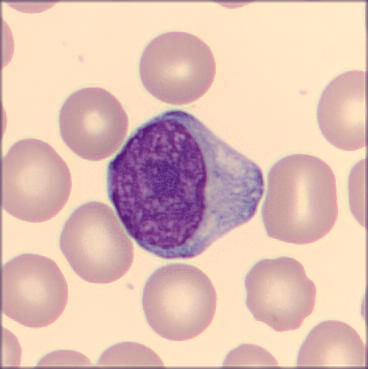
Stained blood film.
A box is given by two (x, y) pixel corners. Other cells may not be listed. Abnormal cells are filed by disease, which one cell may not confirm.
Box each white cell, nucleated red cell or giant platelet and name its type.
Hyperbasophilic/activated lymphocyte: (105, 106)-(261, 260)